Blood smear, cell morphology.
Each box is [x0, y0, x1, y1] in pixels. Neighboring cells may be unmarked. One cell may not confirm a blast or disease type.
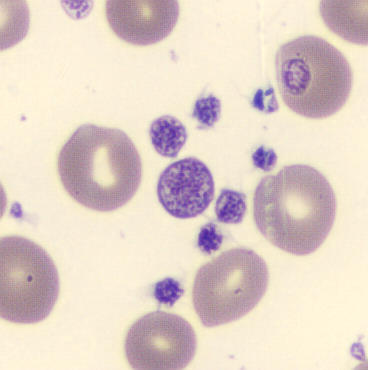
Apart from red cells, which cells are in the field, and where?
Giant platelet: [154, 156, 217, 220]